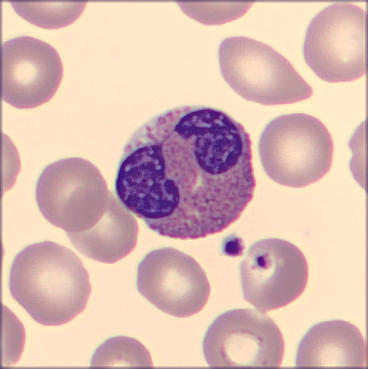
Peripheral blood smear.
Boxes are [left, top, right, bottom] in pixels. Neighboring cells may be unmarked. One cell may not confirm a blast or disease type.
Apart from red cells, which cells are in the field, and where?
Eosinophil: [113, 103, 256, 242]